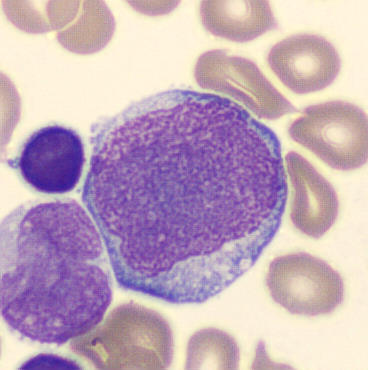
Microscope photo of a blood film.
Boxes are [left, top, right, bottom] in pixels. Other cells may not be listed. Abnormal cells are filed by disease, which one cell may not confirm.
Monoblast: [2, 351, 105, 370]
Monoblast: [85, 77, 290, 310]